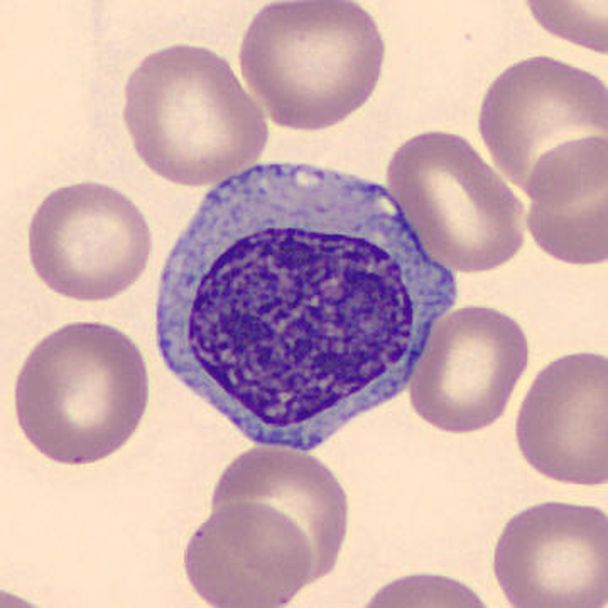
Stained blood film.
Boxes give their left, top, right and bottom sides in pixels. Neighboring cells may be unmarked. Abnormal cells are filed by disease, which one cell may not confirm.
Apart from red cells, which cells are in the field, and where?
Monoblast: left=150, top=158, right=454, bottom=454